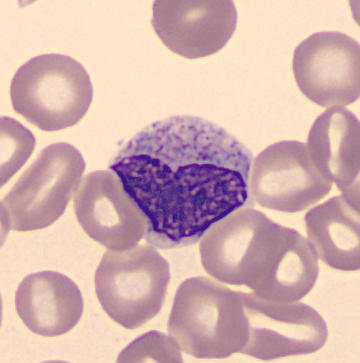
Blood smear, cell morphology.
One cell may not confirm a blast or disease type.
This is a metamyelocyte.